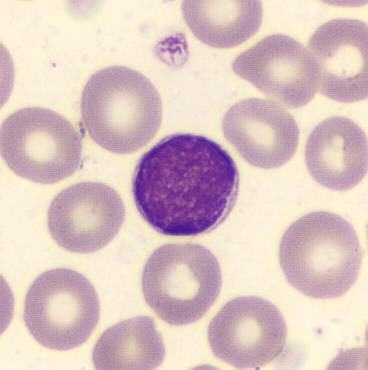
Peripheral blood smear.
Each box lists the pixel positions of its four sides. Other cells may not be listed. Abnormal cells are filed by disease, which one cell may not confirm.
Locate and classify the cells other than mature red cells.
Mantle cell lymphoma cell: left=131, top=131, right=240, bottom=239